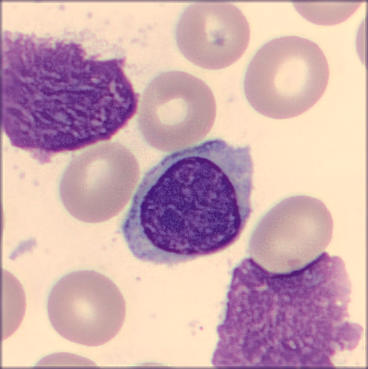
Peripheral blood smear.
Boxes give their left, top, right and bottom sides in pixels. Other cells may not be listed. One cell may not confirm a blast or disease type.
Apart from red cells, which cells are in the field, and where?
Lysed cell: left=0, top=22, right=174, bottom=140
Chronic lymphocytic leukemia cell: left=122, top=137, right=255, bottom=266
Lysed cell: left=207, top=251, right=347, bottom=362
3 cells are marked: lysed cell (2) and chronic lymphocytic leukemia cell (1).